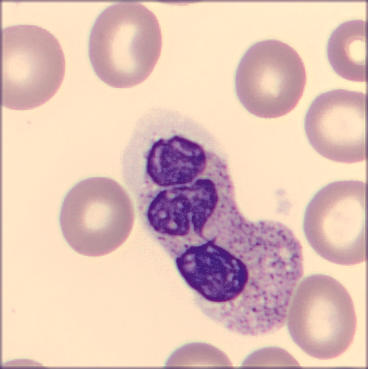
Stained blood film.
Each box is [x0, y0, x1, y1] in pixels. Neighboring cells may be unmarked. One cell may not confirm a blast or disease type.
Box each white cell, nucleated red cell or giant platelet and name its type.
Neutrophil: [121, 101, 290, 339]